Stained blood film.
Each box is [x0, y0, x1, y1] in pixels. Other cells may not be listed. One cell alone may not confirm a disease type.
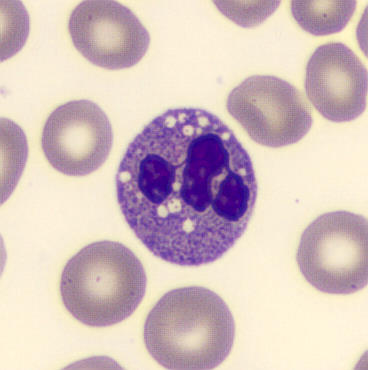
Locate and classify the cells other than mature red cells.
Neutrophil: [113, 104, 261, 269]